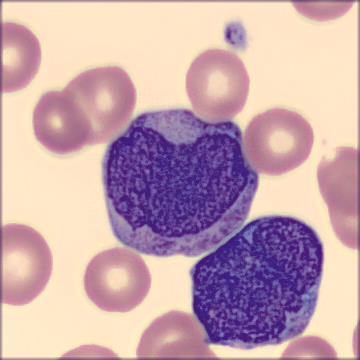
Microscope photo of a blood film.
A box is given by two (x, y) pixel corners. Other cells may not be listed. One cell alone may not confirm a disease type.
(101, 106)-(260, 258): acute promyelocytic leukemia (AML-M3) cell
(188, 213)-(325, 349): acute promyelocytic leukemia (AML-M3) cell